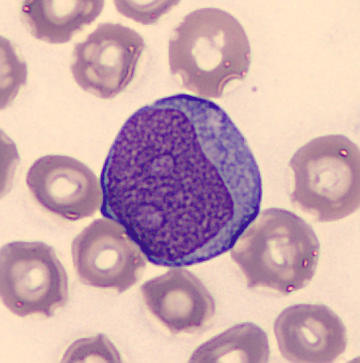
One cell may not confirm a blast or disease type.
Blood smear, cell morphology.
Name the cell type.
The cell is a myeloblast.